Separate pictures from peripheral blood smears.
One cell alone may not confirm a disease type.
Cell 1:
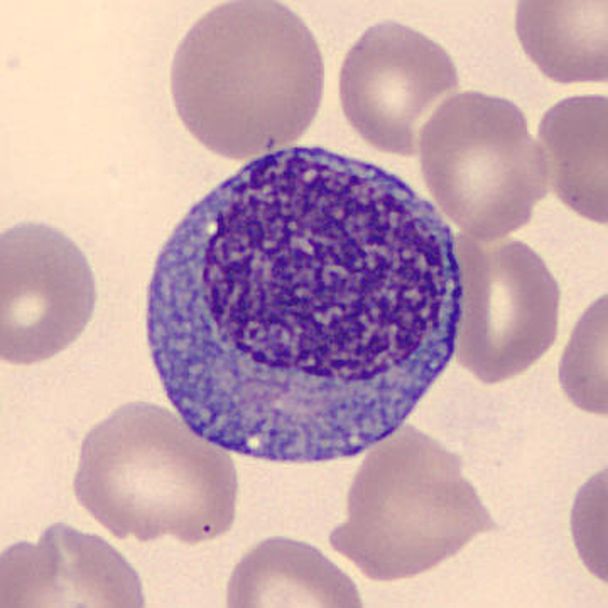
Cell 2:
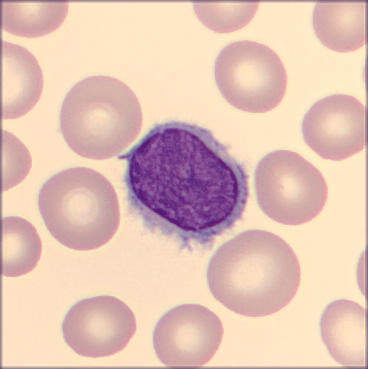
Cell 1: monoblast
Cell 2: marginal zone lymphoma cell